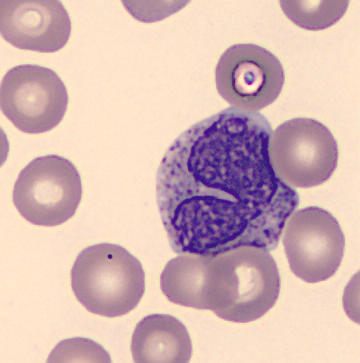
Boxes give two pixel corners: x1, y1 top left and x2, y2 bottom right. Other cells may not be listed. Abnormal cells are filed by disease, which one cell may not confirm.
Stained blood film.
Metamyelocyte: x1=152 y1=105 x2=298 y2=259